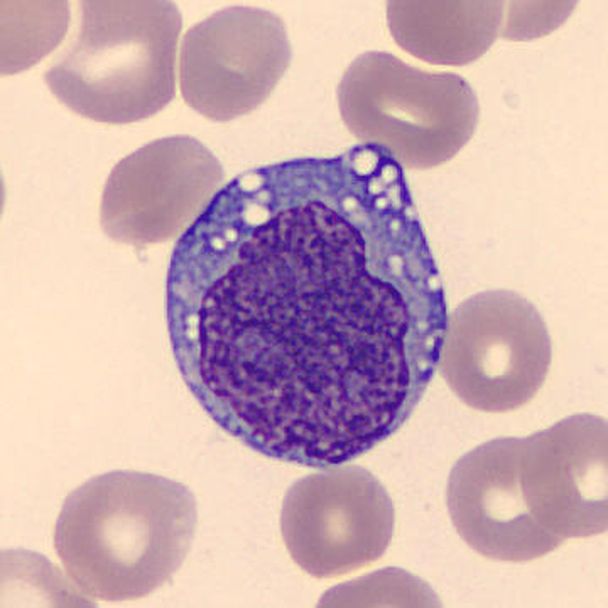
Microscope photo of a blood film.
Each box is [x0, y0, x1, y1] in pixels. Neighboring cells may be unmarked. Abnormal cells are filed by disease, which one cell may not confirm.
[164, 142, 448, 473]: monoblast